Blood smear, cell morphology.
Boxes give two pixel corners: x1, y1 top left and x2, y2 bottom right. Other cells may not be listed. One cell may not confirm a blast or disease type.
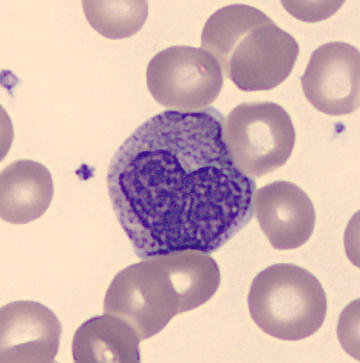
Metamyelocyte: x1=103 y1=107 x2=254 y2=261